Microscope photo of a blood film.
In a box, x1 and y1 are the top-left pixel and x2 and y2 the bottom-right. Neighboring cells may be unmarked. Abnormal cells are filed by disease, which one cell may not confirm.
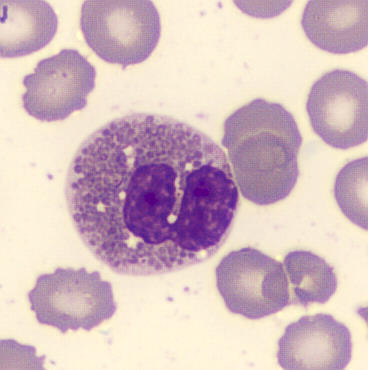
x1=62 y1=108 x2=241 y2=278: eosinophil